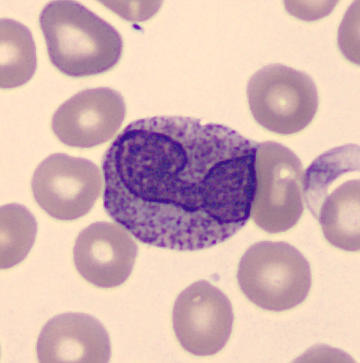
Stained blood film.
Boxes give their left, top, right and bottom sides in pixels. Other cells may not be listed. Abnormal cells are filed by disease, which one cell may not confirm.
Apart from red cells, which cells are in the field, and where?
Metamyelocyte: left=98, top=111, right=259, bottom=255